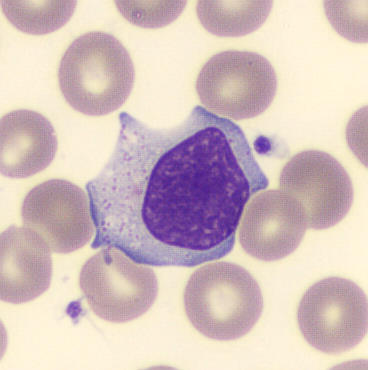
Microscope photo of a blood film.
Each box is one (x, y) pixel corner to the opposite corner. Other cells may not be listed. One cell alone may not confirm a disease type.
Hyperbasophilic/activated lymphocyte: (83, 105) to (267, 268)